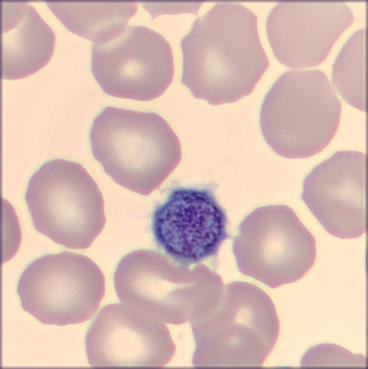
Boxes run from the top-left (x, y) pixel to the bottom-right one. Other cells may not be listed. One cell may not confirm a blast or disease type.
Microscope photo of a blood film.
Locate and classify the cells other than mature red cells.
Giant platelet: (149, 185) to (230, 264)